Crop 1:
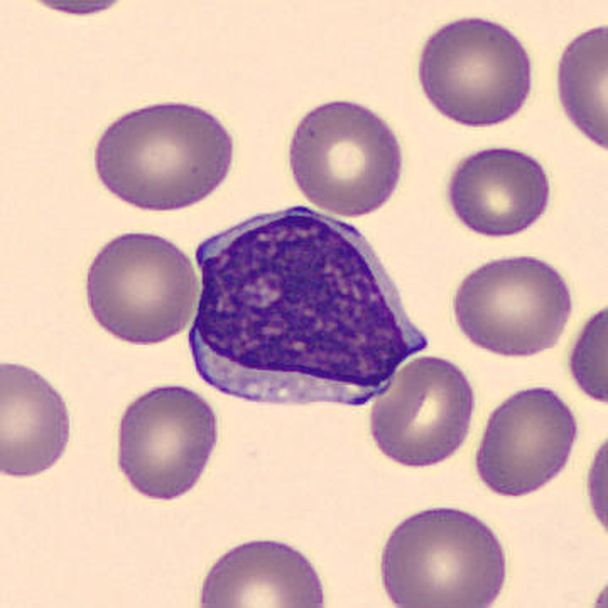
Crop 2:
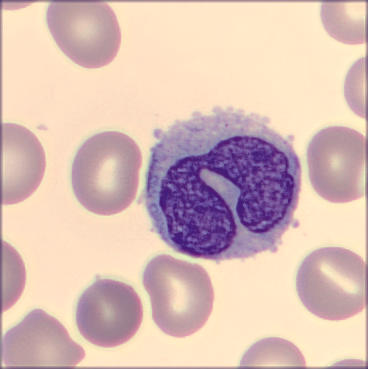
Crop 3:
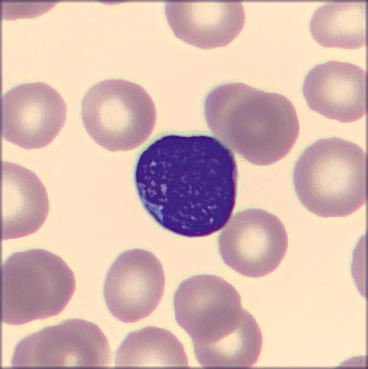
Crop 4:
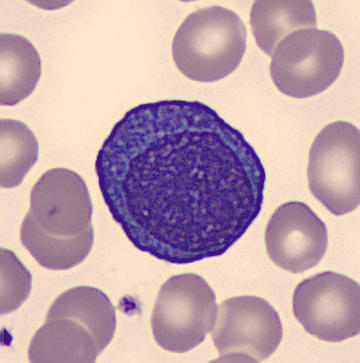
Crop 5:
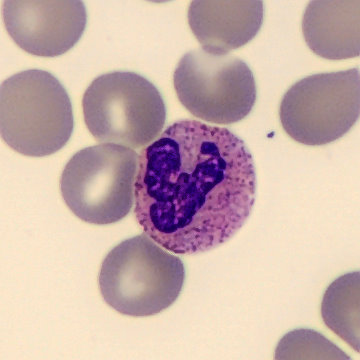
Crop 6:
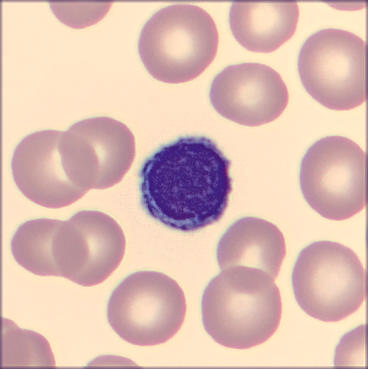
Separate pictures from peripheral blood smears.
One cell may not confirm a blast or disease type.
Crop 1: marginal zone lymphoma cell
Crop 2: monocyte
Crop 3: lymphoblast
Crop 4: hyperbasophilic/activated lymphocyte
Crop 5: neutrophil
Crop 6: lymphocyte